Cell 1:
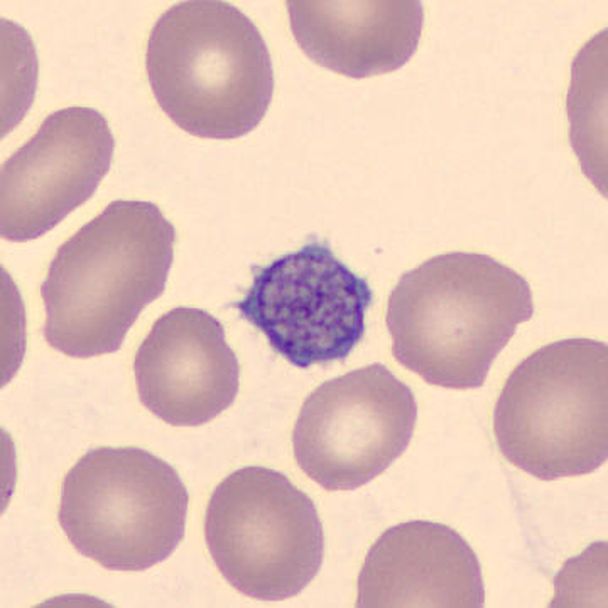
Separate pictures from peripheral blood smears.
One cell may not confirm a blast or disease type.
Giant platelet.
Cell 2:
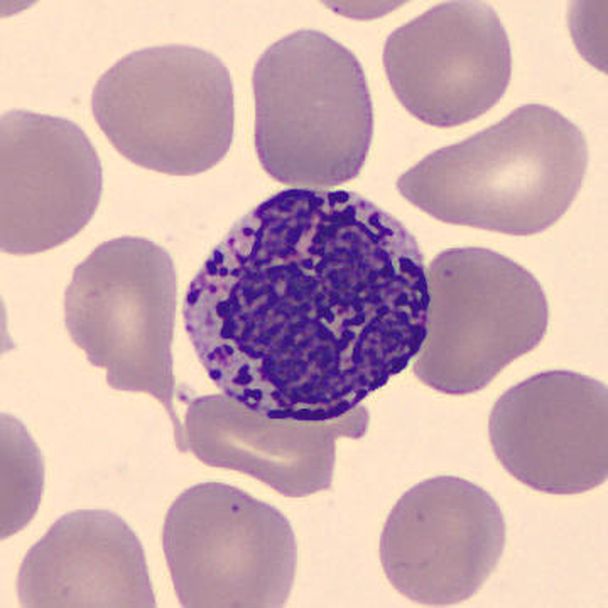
Basophil.